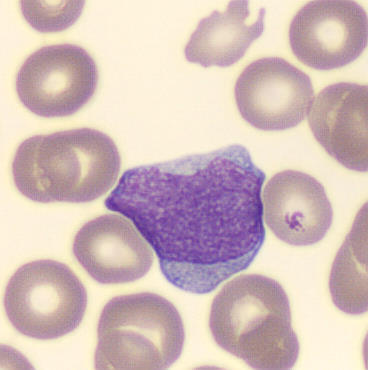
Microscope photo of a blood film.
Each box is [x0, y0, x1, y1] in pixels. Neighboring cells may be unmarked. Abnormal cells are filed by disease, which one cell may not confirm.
[106, 141, 270, 294]: undifferentiated blast